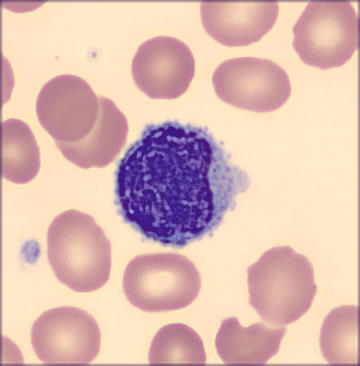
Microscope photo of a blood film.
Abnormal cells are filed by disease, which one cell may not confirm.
Lymphocyte.